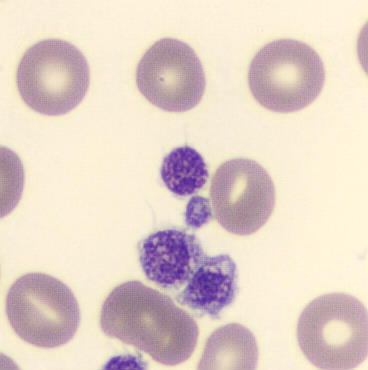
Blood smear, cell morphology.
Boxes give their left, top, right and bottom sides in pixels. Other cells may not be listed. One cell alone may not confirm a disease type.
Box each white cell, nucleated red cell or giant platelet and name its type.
Giant platelet: left=119, top=217, right=187, bottom=277
Giant platelet: left=156, top=130, right=217, bottom=183
Giant platelet: left=178, top=255, right=241, bottom=315
3 cells are marked: giant platelet (3).